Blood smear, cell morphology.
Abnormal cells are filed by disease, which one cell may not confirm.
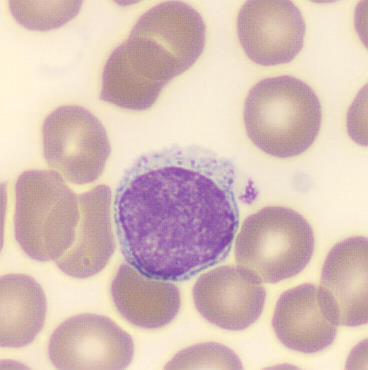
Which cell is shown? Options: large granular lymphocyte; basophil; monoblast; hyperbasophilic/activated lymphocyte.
Large granular lymphocyte.